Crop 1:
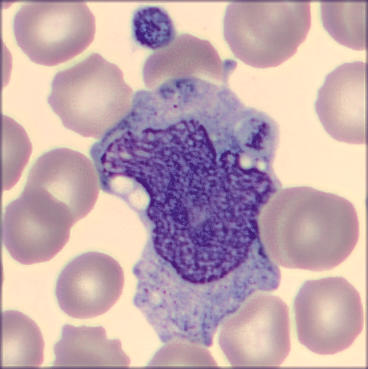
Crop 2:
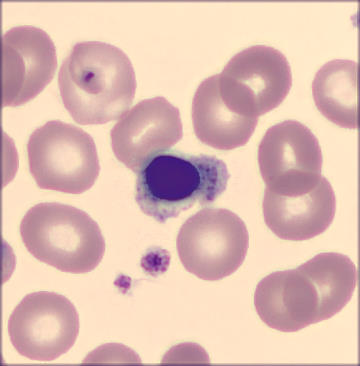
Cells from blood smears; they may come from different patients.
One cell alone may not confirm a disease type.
Crop 1: monocyte
Crop 2: erythroblast